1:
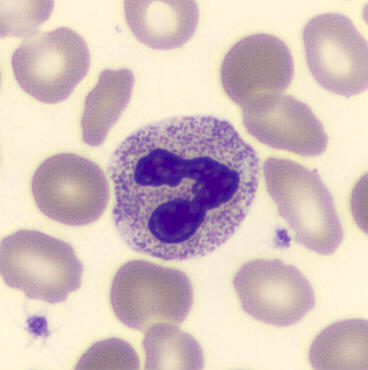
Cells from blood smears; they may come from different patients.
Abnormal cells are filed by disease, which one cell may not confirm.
Neutrophil.
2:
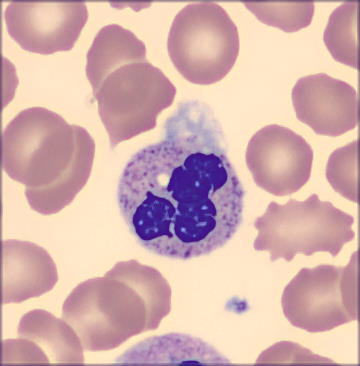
Neutrophil.